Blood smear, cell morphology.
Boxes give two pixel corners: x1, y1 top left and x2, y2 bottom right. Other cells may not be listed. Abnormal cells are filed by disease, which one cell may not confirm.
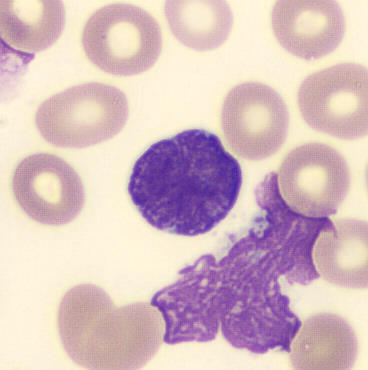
x1=125 y1=124 x2=244 y2=240: mantle cell lymphoma cell
x1=132 y1=229 x2=333 y2=330: lysed cell